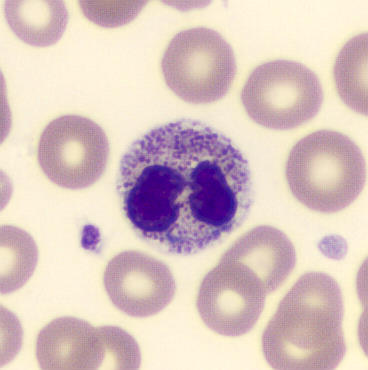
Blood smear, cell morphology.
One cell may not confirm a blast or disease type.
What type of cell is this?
Neutrophil.